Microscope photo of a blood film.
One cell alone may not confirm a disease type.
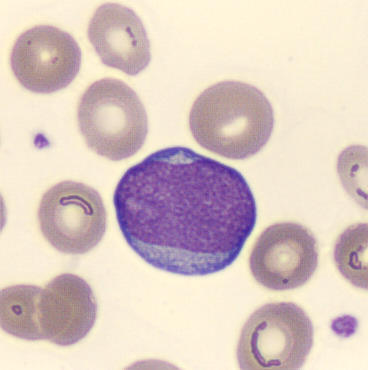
This is an undifferentiated blast.